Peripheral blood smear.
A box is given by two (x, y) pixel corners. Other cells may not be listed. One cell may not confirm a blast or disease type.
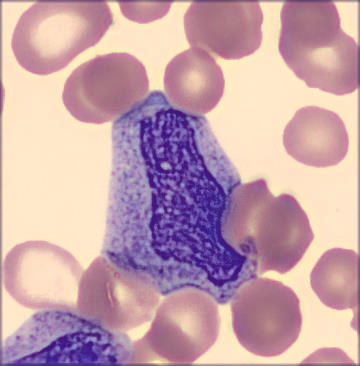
Myelocyte: (97, 85)-(260, 307)